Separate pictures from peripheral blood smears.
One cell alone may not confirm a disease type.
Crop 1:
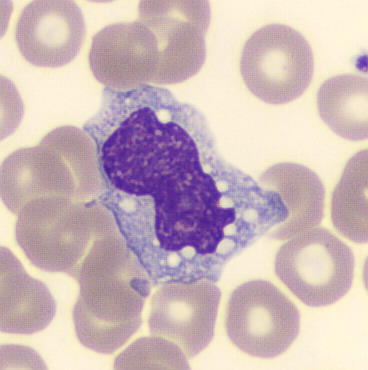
Monocyte.
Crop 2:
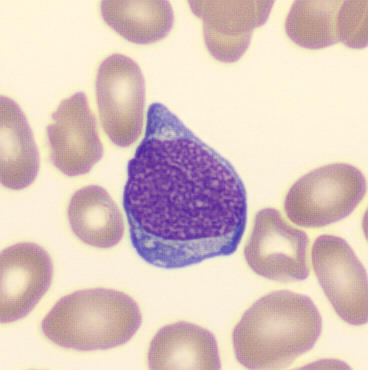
Myeloblast.
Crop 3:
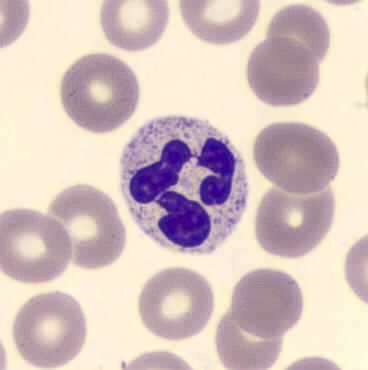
Neutrophil.